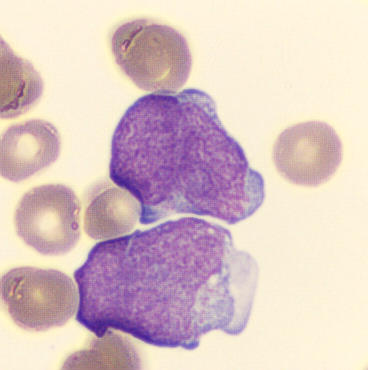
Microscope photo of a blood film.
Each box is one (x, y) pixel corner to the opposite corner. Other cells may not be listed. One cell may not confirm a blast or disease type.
Acute promyelocytic leukemia (AML-M3) cell: (69, 211) to (260, 351)
Acute promyelocytic leukemia (AML-M3) cell: (103, 84) to (266, 230)